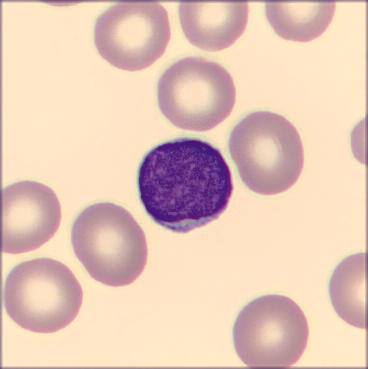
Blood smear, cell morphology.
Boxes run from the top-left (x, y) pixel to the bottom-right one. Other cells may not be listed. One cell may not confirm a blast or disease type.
Chronic lymphocytic leukemia cell: (135, 135) to (234, 235)